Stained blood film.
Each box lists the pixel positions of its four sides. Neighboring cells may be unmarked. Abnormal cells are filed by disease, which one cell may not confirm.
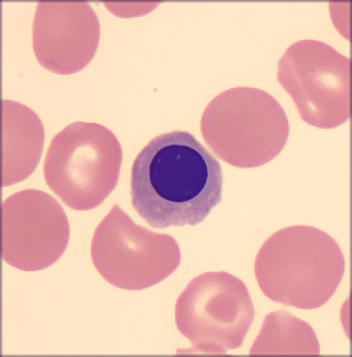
Erythroblast: left=129, top=130, right=222, bottom=229